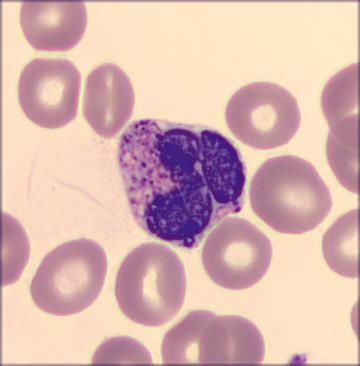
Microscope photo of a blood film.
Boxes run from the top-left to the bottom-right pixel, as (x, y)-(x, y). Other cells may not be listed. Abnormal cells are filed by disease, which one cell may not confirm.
Basophil: (115, 114)-(244, 248)